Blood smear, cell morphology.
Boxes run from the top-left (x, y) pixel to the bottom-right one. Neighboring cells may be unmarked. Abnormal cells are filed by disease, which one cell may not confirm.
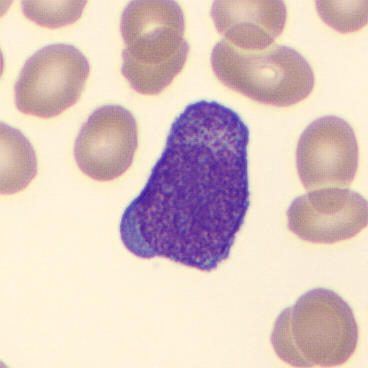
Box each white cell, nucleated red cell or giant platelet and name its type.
Acute promyelocytic leukemia (AML-M3) cell: (117, 99) to (258, 273)